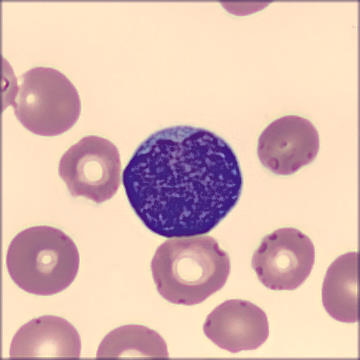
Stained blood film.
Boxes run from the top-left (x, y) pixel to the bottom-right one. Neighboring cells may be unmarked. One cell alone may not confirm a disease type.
(121, 121) to (245, 238): lymphoblast